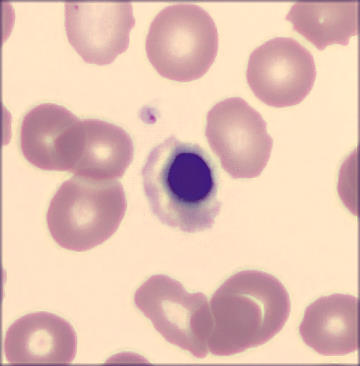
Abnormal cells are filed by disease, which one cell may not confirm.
Peripheral blood smear.
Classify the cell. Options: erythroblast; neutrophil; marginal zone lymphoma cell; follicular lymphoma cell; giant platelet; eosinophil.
The cell is an erythroblast.